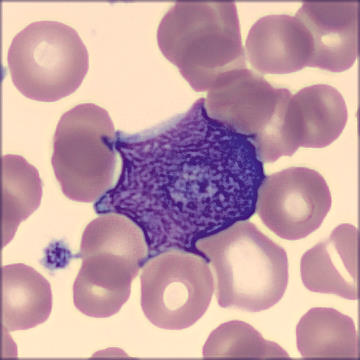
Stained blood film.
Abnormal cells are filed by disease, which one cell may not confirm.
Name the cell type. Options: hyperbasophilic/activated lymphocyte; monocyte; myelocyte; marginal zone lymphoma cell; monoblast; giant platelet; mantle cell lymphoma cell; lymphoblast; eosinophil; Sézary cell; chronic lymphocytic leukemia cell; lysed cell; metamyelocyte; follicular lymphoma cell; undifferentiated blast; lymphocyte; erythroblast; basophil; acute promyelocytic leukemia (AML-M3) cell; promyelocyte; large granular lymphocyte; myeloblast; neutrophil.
This is a lymphoblast.